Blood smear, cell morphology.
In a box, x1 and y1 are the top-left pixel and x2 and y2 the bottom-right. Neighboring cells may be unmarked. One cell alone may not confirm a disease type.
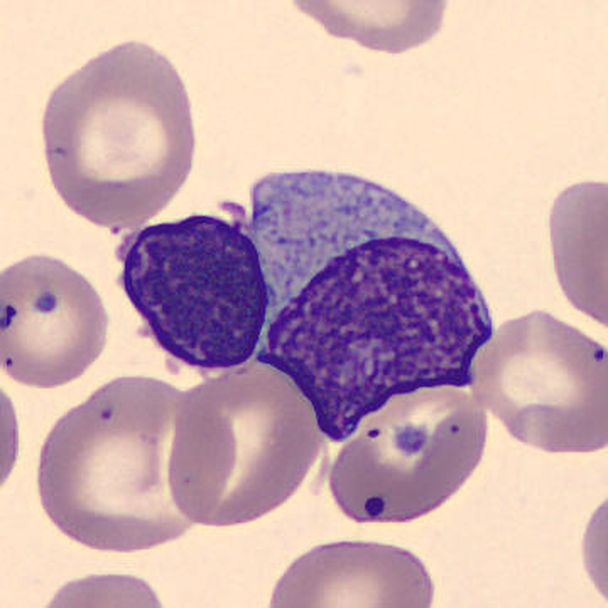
x1=250 y1=166 x2=491 y2=440: myeloblast